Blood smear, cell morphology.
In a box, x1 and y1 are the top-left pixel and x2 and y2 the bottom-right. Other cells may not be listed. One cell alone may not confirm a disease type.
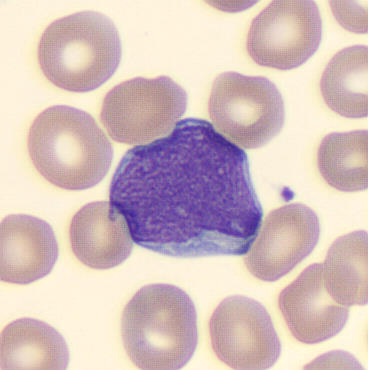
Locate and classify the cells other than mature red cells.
Mantle cell lymphoma cell: x1=107 y1=117 x2=264 y2=261